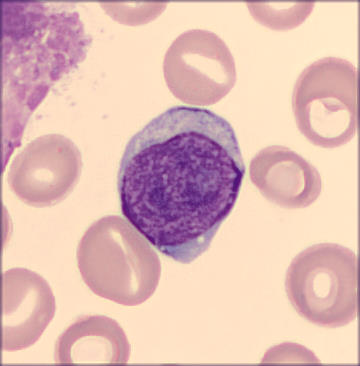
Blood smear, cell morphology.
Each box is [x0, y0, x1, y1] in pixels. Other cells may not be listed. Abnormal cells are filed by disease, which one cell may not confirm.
[0, 0, 90, 129]: lysed cell
[114, 105, 247, 263]: chronic lymphocytic leukemia cell